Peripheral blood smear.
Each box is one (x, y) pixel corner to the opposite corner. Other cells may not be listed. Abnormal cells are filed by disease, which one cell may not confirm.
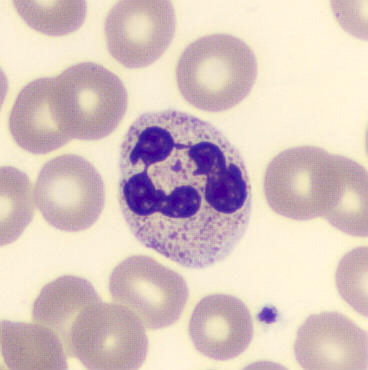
Neutrophil: (114, 107) to (255, 269)